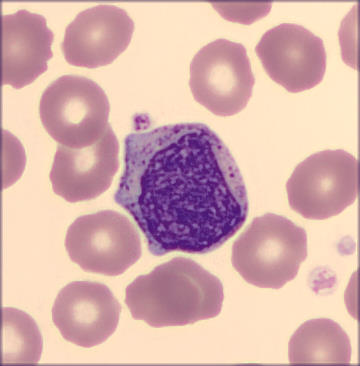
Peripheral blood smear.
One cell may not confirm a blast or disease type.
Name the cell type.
Myelocyte.